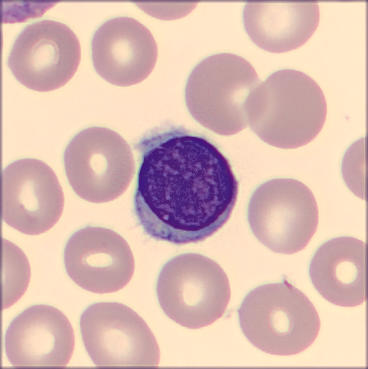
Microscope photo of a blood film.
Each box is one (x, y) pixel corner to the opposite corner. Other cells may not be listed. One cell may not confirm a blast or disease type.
Chronic lymphocytic leukemia cell: (2, 0) to (74, 23)
Chronic lymphocytic leukemia cell: (132, 125) to (238, 245)